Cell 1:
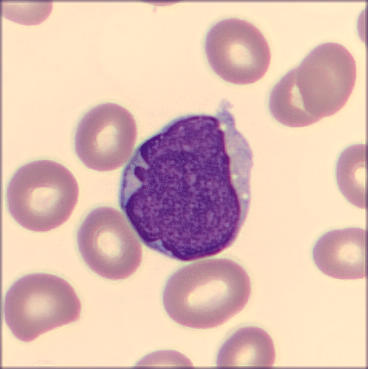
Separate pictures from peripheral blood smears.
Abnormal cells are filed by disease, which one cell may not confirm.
Lymphoblast.
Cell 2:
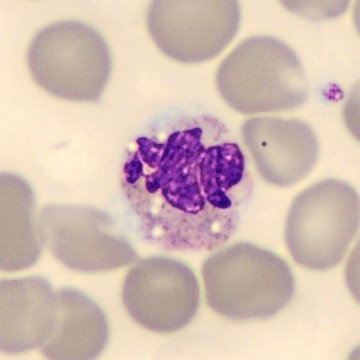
Neutrophil.
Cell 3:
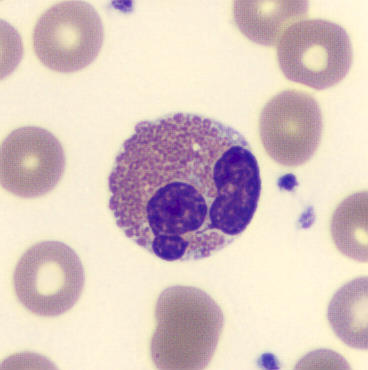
Eosinophil.
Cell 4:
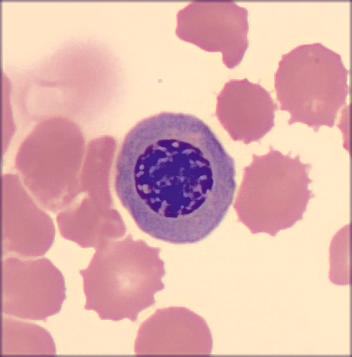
Erythroblast.
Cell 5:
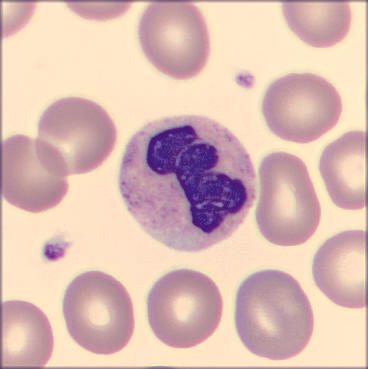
Neutrophil.
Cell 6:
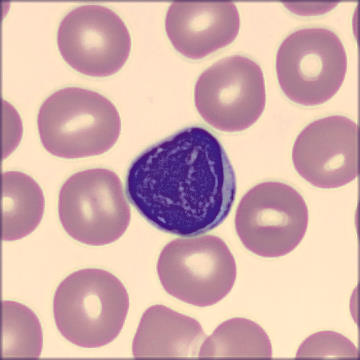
Chronic lymphocytic leukemia cell.
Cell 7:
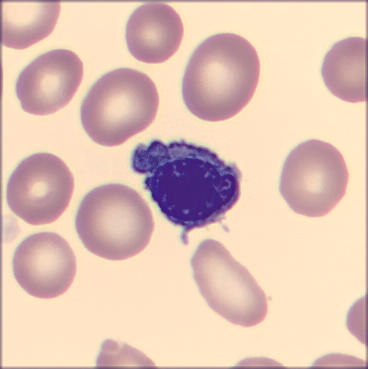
Erythroblast.
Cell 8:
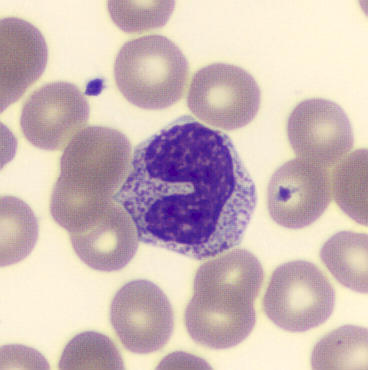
Metamyelocyte.